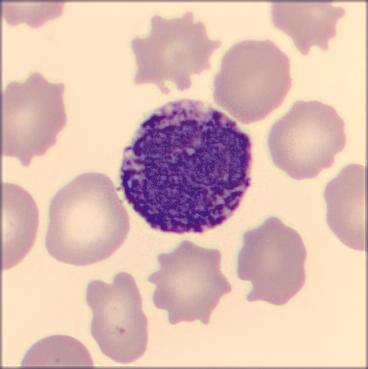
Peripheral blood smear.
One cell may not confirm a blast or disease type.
Cell type: basophil.